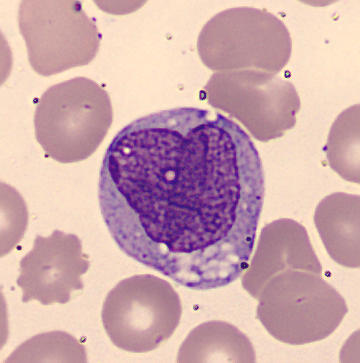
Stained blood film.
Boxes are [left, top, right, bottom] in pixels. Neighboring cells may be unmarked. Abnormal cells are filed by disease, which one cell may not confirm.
Monoblast: [94, 102, 263, 291]